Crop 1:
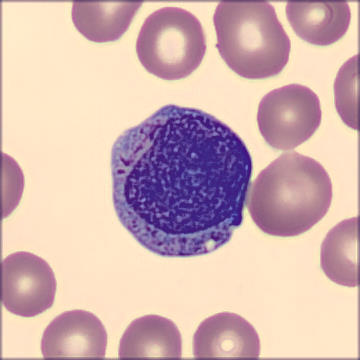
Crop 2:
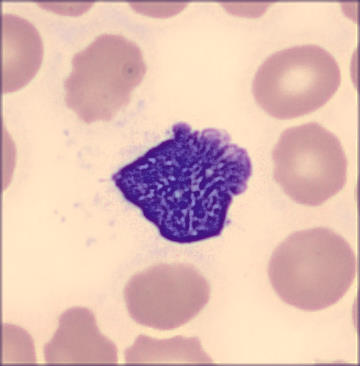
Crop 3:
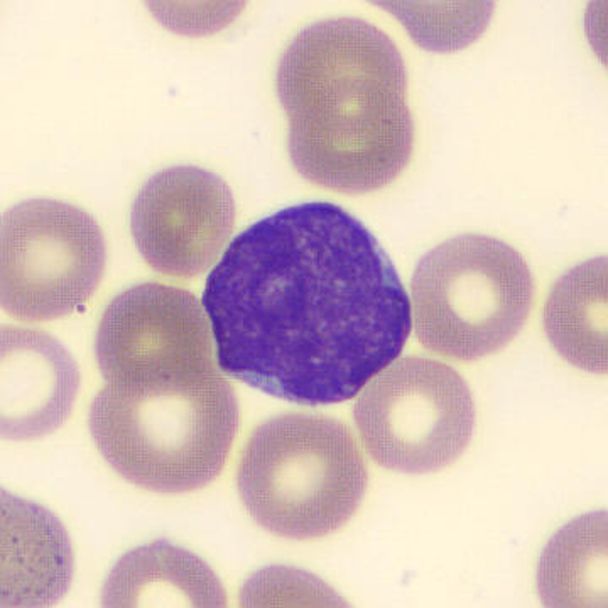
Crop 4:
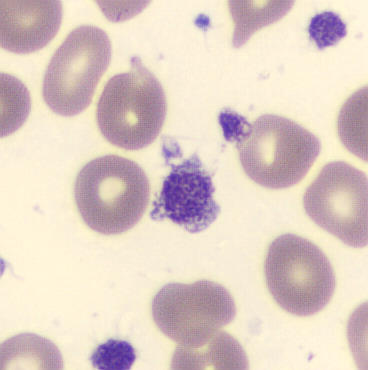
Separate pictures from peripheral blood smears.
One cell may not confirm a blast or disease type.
Crop 1: acute promyelocytic leukemia (AML-M3) cell
Crop 2: lysed cell
Crop 3: undifferentiated blast
Crop 4: giant platelet